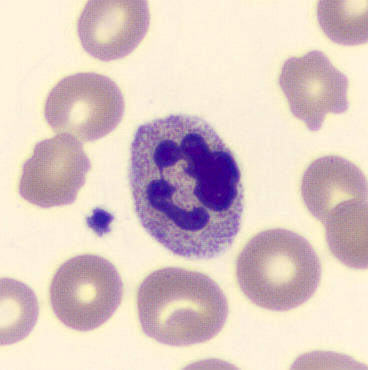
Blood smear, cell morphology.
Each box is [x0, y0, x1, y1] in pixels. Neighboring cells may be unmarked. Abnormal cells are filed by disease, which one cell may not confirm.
Neutrophil: [126, 110, 248, 262]